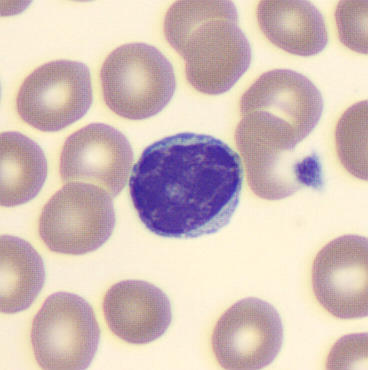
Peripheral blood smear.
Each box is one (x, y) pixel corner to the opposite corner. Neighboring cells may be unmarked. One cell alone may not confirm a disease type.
(128, 128) to (244, 240): chronic lymphocytic leukemia cell